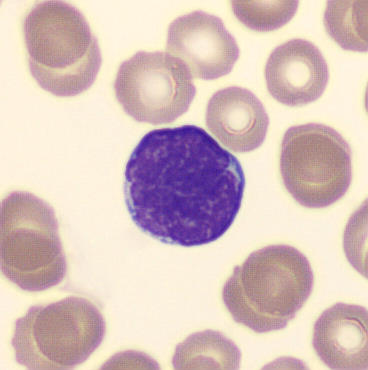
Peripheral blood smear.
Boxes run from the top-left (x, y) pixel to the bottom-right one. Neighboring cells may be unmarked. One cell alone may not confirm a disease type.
(121, 122) to (249, 250): mantle cell lymphoma cell